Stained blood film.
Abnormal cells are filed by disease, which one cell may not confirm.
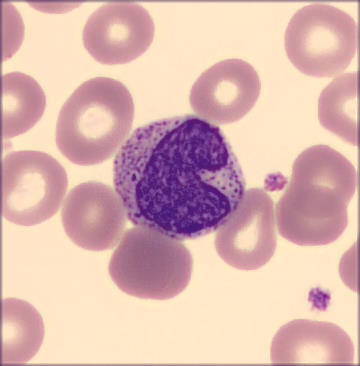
This is a metamyelocyte.